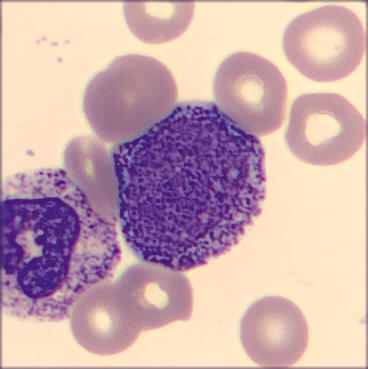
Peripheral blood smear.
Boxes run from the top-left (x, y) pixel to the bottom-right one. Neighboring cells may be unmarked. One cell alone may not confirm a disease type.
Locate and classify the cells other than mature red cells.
Neutrophil: (0, 167) to (115, 285)
Promyelocyte: (109, 100) to (268, 273)